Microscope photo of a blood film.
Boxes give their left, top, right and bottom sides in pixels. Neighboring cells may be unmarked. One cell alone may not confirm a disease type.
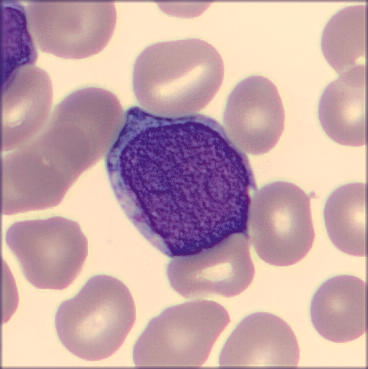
left=102, top=104, right=256, bottom=259: myeloblast